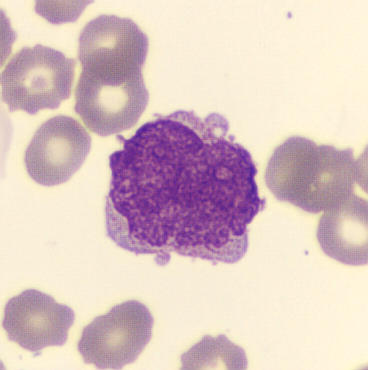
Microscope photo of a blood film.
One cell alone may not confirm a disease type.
This is an acute promyelocytic leukemia (AML-M3) cell.